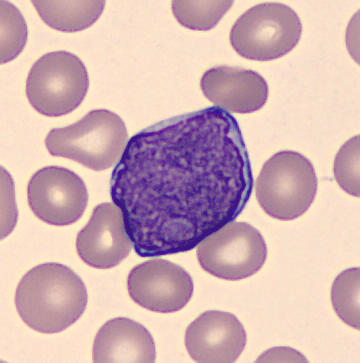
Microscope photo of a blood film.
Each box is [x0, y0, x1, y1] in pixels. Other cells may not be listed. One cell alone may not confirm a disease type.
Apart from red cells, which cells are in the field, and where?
Lymphoblast: [110, 103, 254, 257]